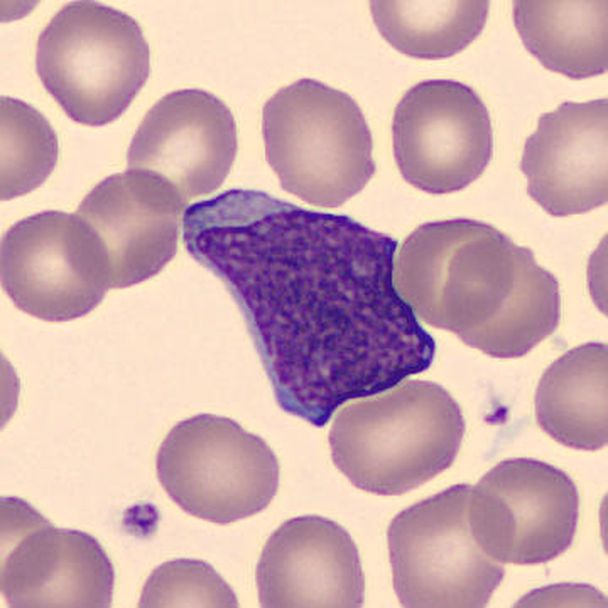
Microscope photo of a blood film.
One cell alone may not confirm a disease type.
Cell type: myeloblast.